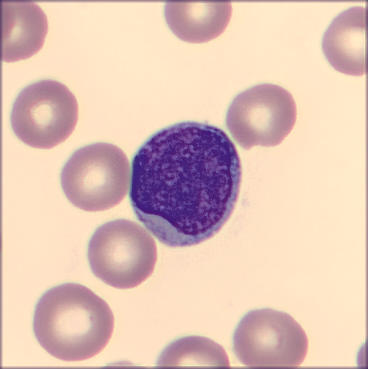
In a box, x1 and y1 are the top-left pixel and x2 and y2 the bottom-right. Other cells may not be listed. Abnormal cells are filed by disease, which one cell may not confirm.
Peripheral blood smear.
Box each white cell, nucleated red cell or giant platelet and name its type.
Undifferentiated blast: x1=128 y1=119 x2=242 y2=248